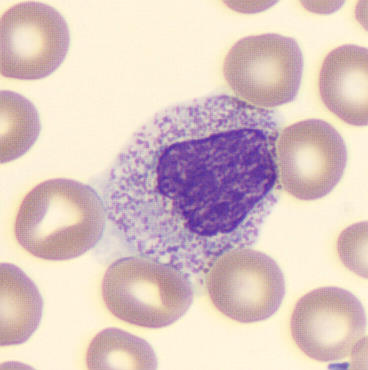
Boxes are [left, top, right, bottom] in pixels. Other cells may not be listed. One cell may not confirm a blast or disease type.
Peripheral blood smear.
[100, 88, 283, 281]: metamyelocyte